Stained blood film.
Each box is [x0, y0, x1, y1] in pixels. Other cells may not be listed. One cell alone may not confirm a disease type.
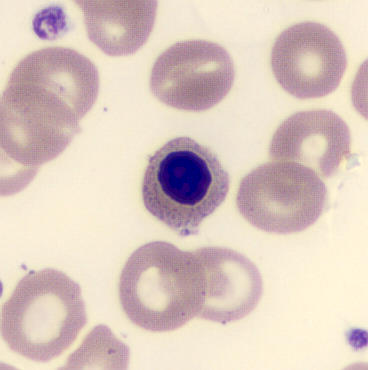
Erythroblast: [139, 132, 230, 231]